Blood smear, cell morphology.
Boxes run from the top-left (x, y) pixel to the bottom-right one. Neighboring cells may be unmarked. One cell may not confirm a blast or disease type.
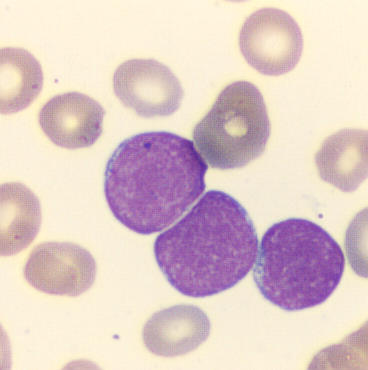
3 cells are marked: lymphoblast (3).
Lymphoblast: (101, 126) to (206, 235)
Lymphoblast: (153, 189) to (259, 298)
Lymphoblast: (254, 215) to (346, 313)